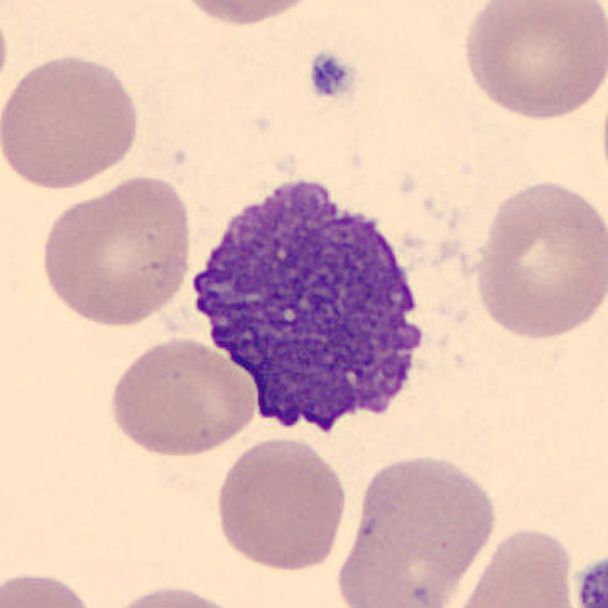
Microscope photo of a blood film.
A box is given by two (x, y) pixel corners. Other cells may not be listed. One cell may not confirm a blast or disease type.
Lysed cell: (192, 179)-(424, 432)
Lysed cell: (572, 552)-(608, 608)